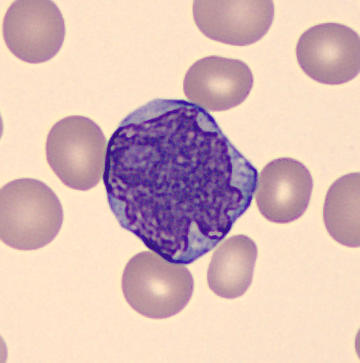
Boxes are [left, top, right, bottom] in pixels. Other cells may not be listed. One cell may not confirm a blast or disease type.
Microscope photo of a blood film.
[100, 95, 256, 265]: lymphoblast